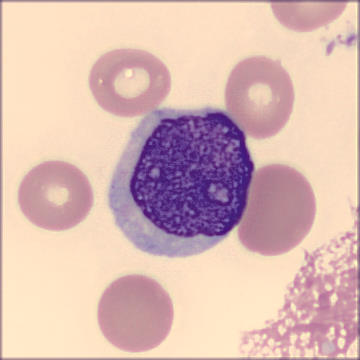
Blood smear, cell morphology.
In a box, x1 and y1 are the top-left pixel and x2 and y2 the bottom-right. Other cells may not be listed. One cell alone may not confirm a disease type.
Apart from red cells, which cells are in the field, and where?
Undifferentiated blast: x1=107 y1=105 x2=256 y2=259